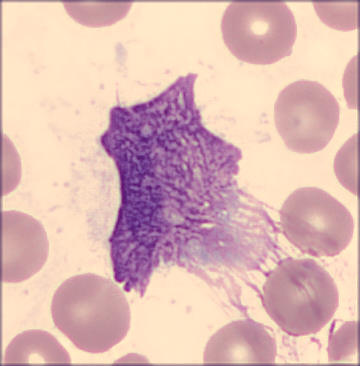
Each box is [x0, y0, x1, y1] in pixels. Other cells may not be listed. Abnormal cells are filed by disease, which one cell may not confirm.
Blood smear, cell morphology.
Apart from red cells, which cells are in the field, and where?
Lysed cell: [99, 73, 244, 298]